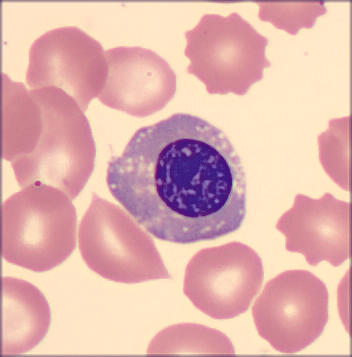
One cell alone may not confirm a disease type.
Blood smear, cell morphology.
Classified as an erythroblast.